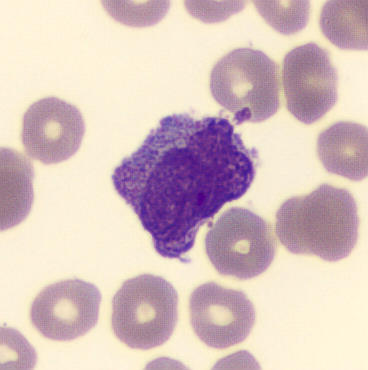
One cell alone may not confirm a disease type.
Peripheral blood smear.
This is an acute promyelocytic leukemia (AML-M3) cell.